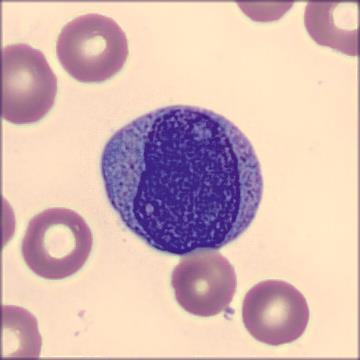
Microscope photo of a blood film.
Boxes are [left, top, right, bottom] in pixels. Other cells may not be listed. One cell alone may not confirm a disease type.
Acute promyelocytic leukemia (AML-M3) cell: [98, 102, 265, 255]